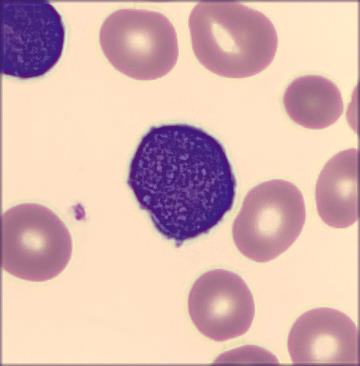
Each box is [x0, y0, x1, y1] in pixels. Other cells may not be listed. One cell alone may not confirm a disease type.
Microscope photo of a blood film.
Lymphoblast: [126, 121, 237, 243]